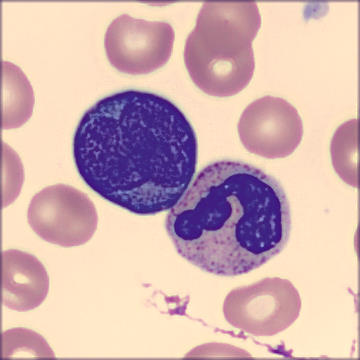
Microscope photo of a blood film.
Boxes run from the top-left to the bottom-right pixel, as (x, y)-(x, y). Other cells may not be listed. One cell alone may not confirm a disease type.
Acute promyelocytic leukemia (AML-M3) cell: (70, 85)-(199, 217)